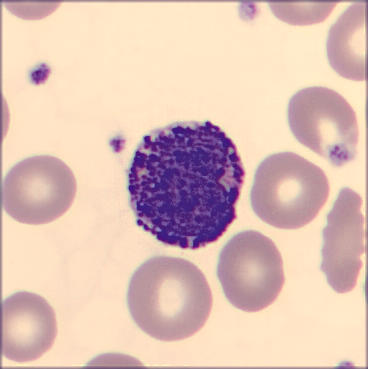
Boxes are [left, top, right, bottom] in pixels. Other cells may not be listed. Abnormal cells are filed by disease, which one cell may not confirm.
Stained blood film.
[125, 119, 245, 250]: basophil